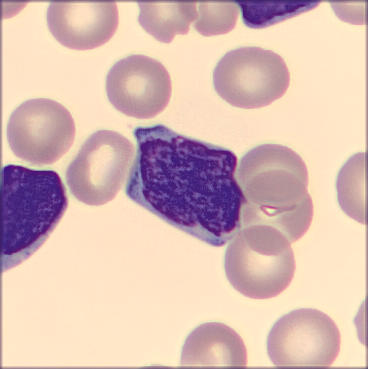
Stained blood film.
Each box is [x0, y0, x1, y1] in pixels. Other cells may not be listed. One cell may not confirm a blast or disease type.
Chronic lymphocytic leukemia cell: [0, 162, 67, 275]
Chronic lymphocytic leukemia cell: [124, 123, 245, 248]
Chronic lymphocytic leukemia cell: [232, 0, 334, 30]
3 cells are marked: chronic lymphocytic leukemia cell (3).